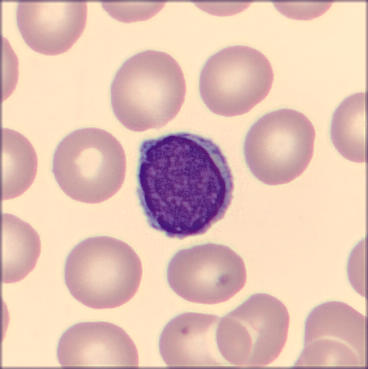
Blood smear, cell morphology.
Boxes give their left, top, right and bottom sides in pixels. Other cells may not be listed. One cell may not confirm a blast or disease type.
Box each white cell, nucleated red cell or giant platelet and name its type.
Lymphocyte: left=133, top=130, right=234, bottom=239